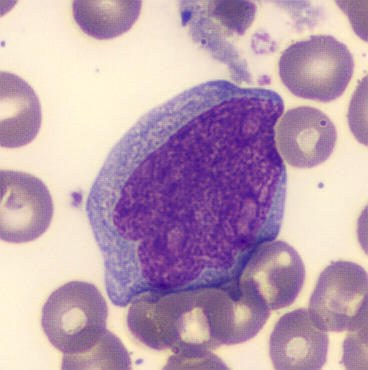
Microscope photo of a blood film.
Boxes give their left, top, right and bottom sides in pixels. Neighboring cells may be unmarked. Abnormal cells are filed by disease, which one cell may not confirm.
Monoblast: left=87, top=78, right=289, bottom=330